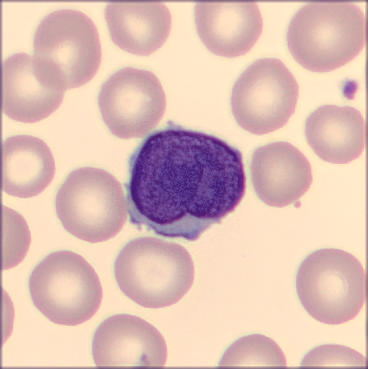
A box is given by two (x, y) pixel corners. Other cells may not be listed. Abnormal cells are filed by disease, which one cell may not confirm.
Stained blood film.
Sézary cell: (125, 121)-(245, 240)